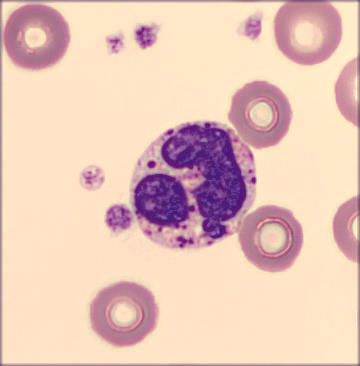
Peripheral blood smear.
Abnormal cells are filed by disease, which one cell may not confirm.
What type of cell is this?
Basophil.